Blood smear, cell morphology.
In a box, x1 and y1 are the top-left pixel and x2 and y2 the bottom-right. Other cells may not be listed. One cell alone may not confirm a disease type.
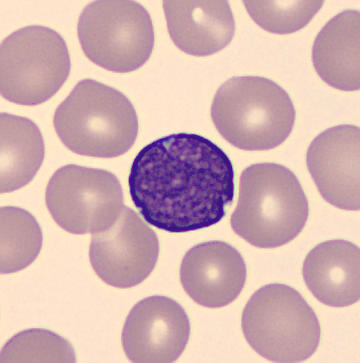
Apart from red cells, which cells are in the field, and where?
Lymphoblast: x1=126 y1=131 x2=236 y2=235